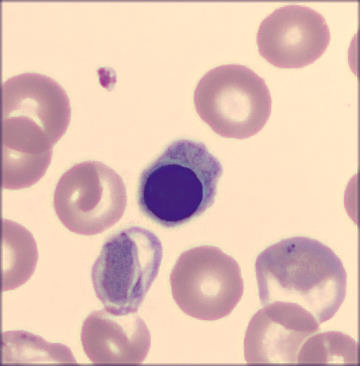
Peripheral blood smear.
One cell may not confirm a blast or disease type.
The cell is an erythroblast.